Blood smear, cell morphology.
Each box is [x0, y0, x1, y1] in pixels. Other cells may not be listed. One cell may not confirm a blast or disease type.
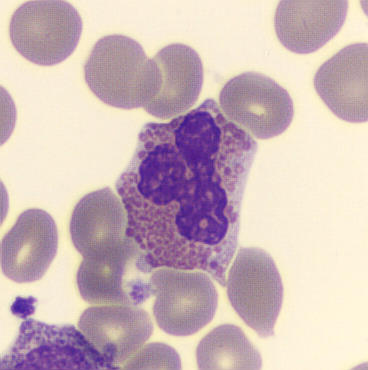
Eosinophil: [113, 99, 260, 281]